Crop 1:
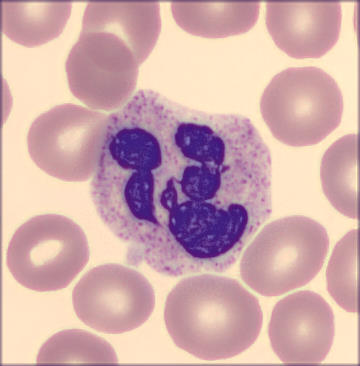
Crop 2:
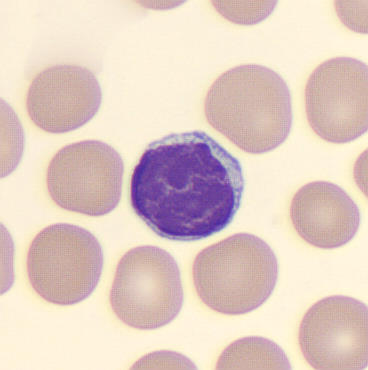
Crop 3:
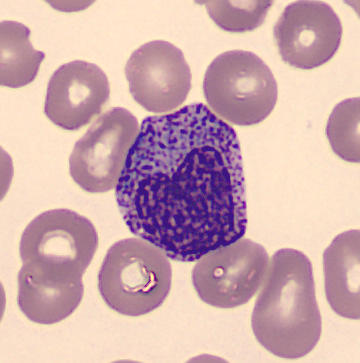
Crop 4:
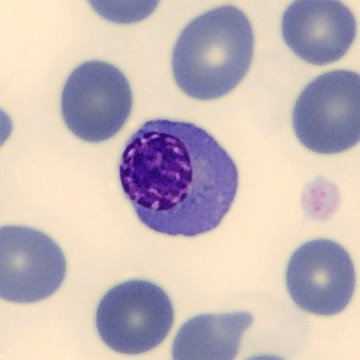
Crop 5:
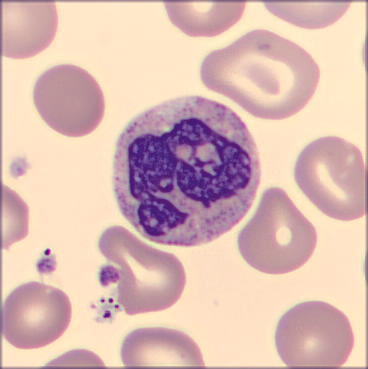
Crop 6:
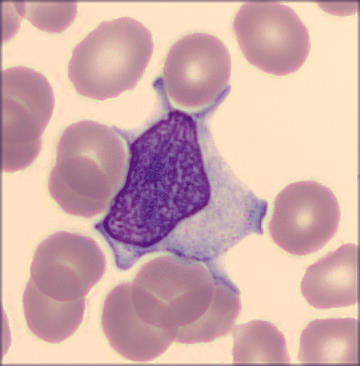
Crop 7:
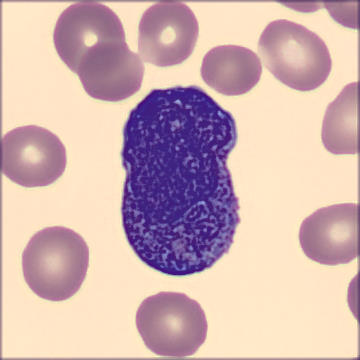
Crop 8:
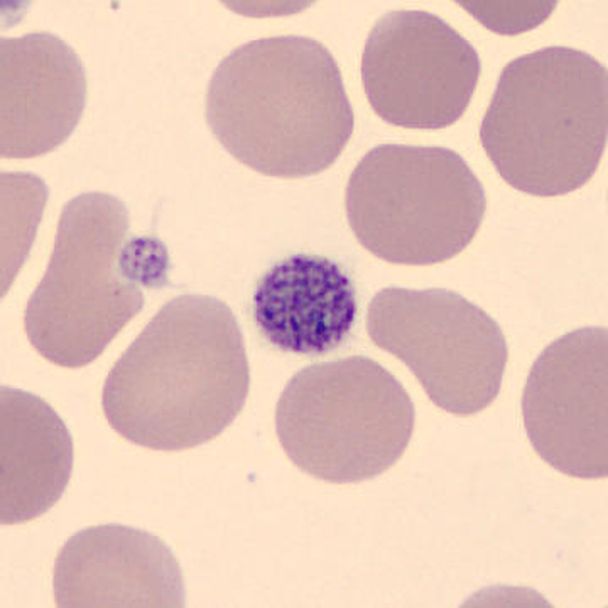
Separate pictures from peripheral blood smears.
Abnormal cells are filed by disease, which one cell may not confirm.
Crop 1: neutrophil
Crop 2: chronic lymphocytic leukemia cell
Crop 3: myelocyte
Crop 4: erythroblast
Crop 5: neutrophil
Crop 6: hyperbasophilic/activated lymphocyte
Crop 7: acute promyelocytic leukemia (AML-M3) cell
Crop 8: giant platelet